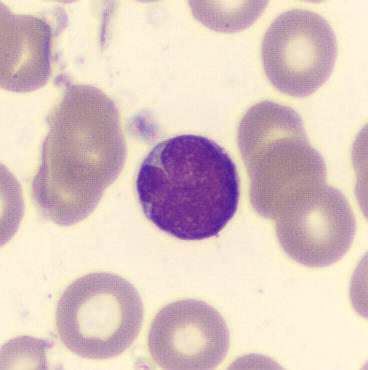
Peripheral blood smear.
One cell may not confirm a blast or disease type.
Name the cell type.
The cell is a mantle cell lymphoma cell.